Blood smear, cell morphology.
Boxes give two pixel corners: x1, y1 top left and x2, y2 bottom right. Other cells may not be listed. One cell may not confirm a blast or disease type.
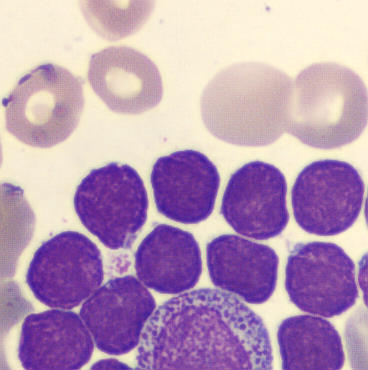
6 cells are marked: follicular lymphoma cell (5) and promyelocyte (1).
Follicular lymphoma cell: x1=9 y1=223 x2=101 y2=300
Follicular lymphoma cell: x1=55 y1=129 x2=157 y2=243
Promyelocyte: x1=140 y1=295 x2=263 y2=370
Follicular lymphoma cell: x1=150 y1=147 x2=220 y2=223
Follicular lymphoma cell: x1=222 y1=146 x2=287 y2=238
Follicular lymphoma cell: x1=287 y1=141 x2=357 y2=243